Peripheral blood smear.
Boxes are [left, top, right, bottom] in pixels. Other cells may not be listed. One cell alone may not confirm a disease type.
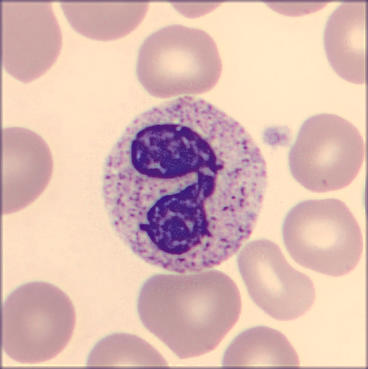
[99, 96, 267, 274]: neutrophil